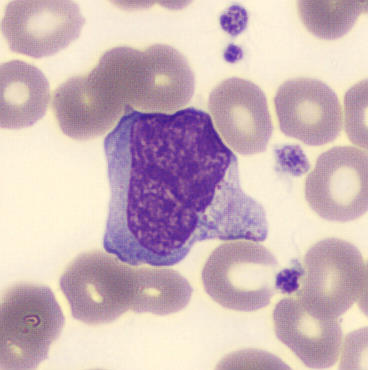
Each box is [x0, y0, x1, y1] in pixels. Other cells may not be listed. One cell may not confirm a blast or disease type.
Microscope photo of a blood film.
[97, 104, 266, 269]: hyperbasophilic/activated lymphocyte